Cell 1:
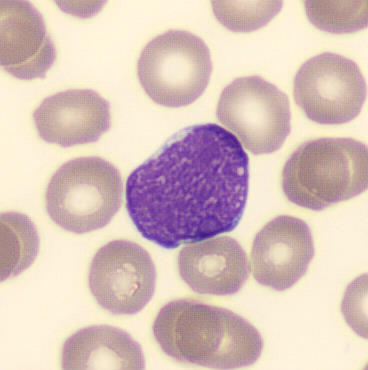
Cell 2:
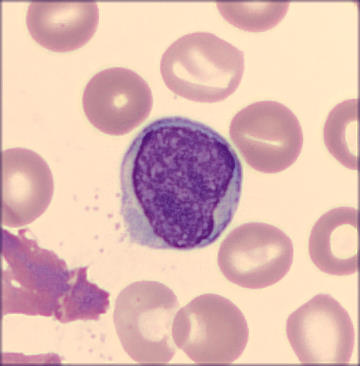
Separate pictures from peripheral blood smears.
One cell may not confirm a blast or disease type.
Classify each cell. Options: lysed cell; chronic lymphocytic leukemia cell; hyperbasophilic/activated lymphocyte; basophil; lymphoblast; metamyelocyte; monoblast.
Cell 1: lymphoblast
Cell 2: chronic lymphocytic leukemia cell